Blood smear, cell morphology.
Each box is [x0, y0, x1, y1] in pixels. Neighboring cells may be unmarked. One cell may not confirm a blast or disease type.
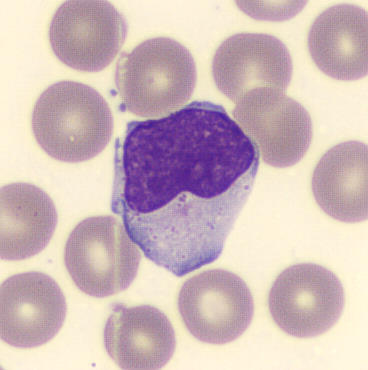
[110, 100, 260, 278]: hyperbasophilic/activated lymphocyte